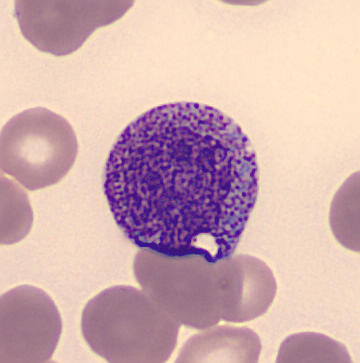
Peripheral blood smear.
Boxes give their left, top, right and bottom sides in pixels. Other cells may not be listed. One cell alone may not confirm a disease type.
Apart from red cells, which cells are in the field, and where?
Promyelocyte: left=100, top=98, right=258, bottom=258